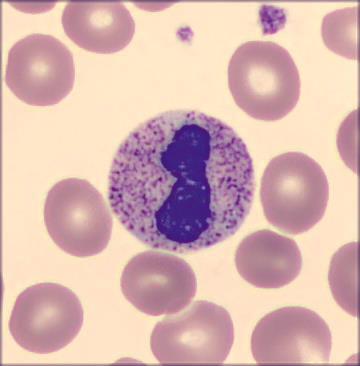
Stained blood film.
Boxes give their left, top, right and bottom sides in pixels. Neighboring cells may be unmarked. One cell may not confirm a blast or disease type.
Neutrophil: left=105, top=105, right=255, bottom=254